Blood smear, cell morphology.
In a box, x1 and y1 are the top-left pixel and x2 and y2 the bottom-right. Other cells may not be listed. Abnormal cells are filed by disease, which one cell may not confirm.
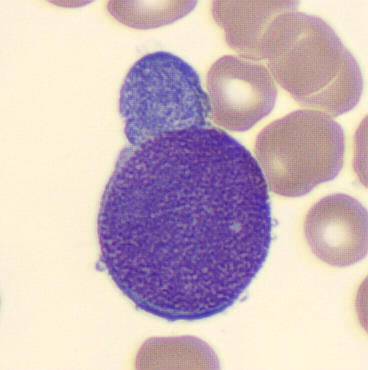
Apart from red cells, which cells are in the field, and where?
Undifferentiated blast: x1=93 y1=124 x2=272 y2=327
Undifferentiated blast: x1=115 y1=47 x2=209 y2=146